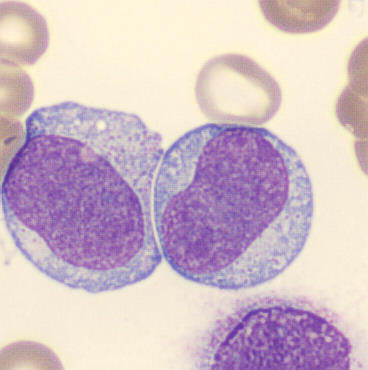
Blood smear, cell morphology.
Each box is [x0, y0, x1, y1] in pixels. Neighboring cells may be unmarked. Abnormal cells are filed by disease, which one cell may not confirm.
[2, 96, 166, 295]: monoblast
[151, 119, 317, 295]: monoblast